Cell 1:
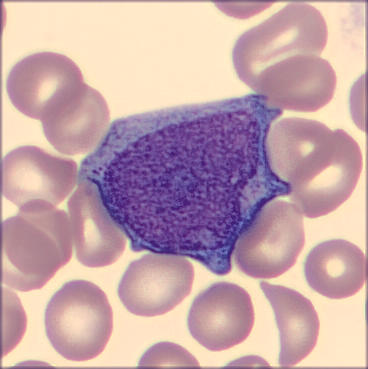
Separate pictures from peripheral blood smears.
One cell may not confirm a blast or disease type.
Monoblast.
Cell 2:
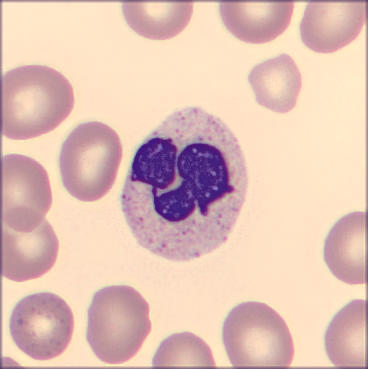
Neutrophil.